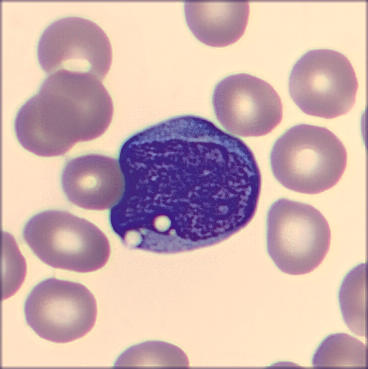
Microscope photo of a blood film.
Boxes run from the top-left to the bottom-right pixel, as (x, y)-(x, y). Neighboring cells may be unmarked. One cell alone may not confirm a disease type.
Lymphoblast: (106, 113)-(264, 257)